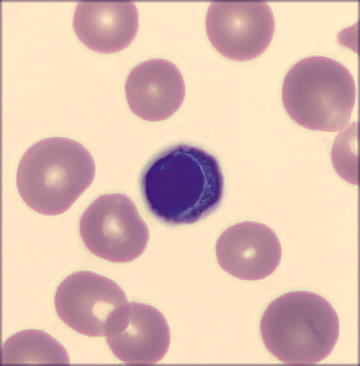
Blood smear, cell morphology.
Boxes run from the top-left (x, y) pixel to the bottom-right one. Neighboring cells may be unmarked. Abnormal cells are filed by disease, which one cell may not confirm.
Erythroblast: (137, 141) to (226, 225)